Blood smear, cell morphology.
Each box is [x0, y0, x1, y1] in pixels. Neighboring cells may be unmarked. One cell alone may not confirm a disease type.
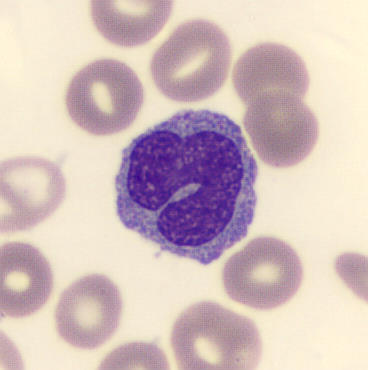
Monocyte: [113, 106, 260, 267]